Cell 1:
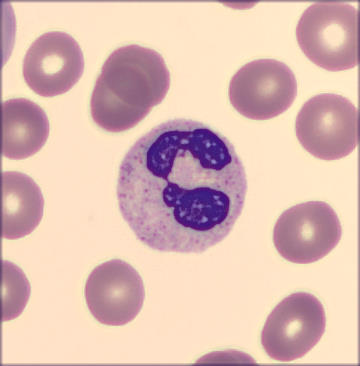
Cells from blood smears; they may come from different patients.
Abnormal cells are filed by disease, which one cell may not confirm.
Neutrophil.
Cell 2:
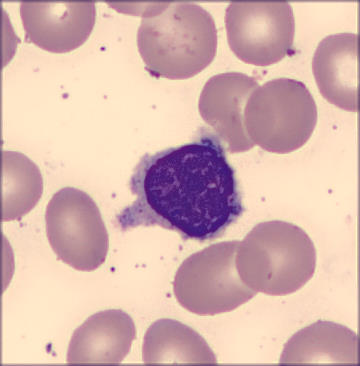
Large granular lymphocyte.
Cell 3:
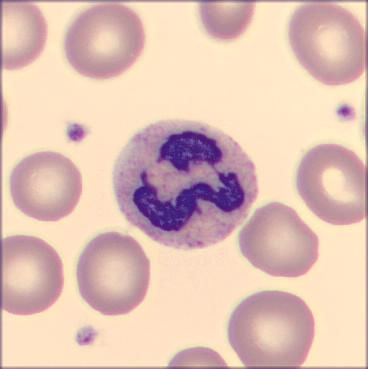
Neutrophil.
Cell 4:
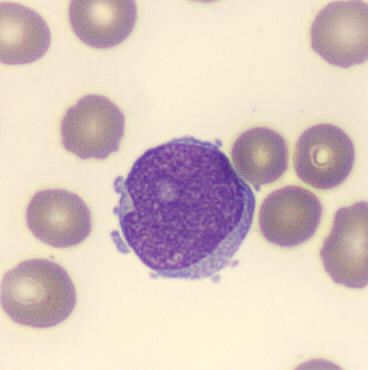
Undifferentiated blast.
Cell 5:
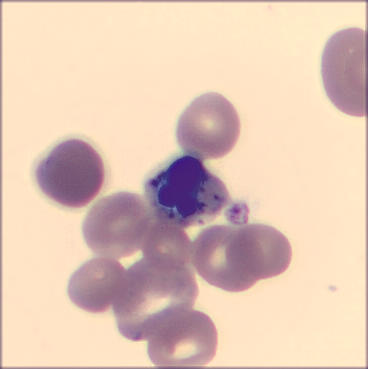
Erythroblast.
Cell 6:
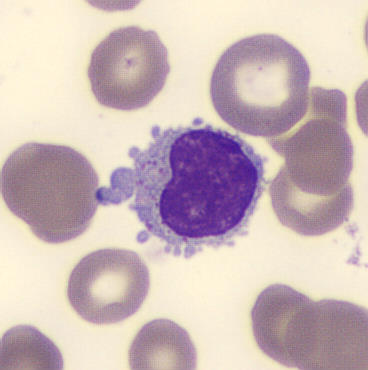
Lymphocyte.
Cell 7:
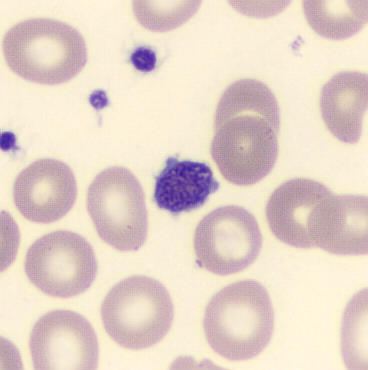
Giant platelet.
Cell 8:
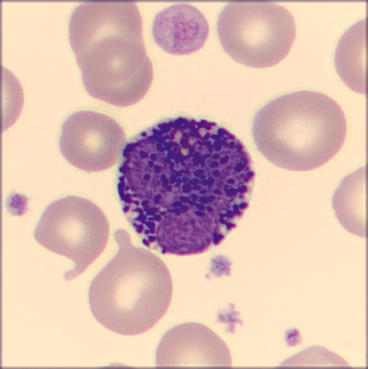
Basophil.